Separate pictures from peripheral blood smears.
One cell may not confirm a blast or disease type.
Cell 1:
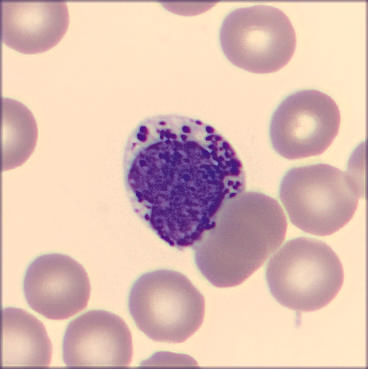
Basophil.
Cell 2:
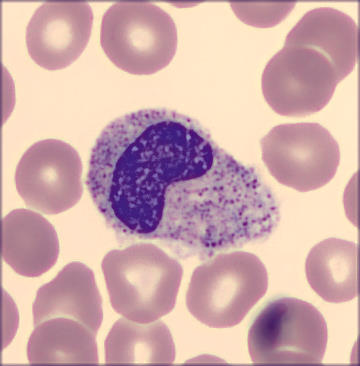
Metamyelocyte.
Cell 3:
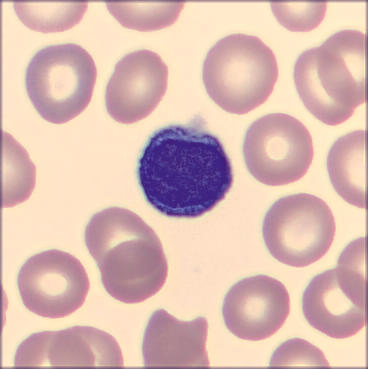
Lymphocyte.
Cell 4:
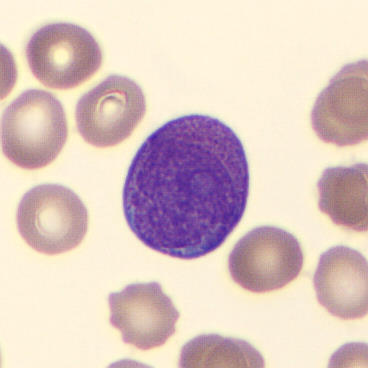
Acute promyelocytic leukemia (AML-M3) cell.
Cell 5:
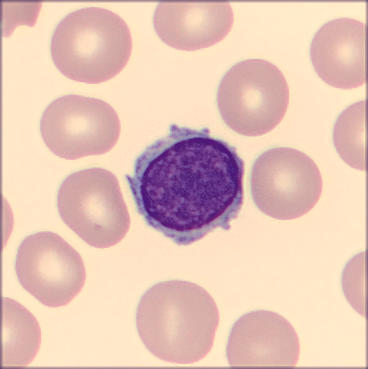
Lymphocyte.
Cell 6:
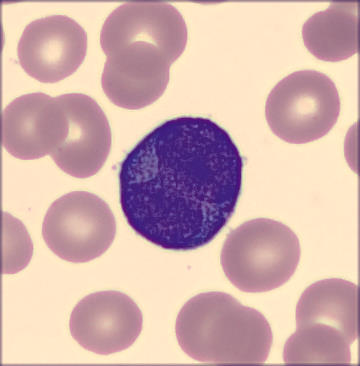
Acute promyelocytic leukemia (AML-M3) cell.
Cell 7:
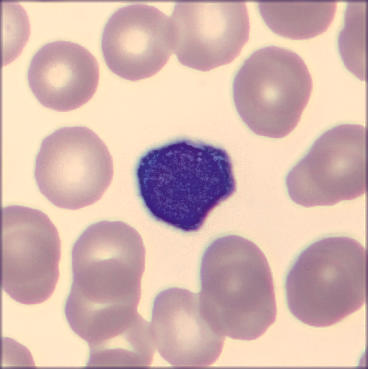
Lymphocyte.
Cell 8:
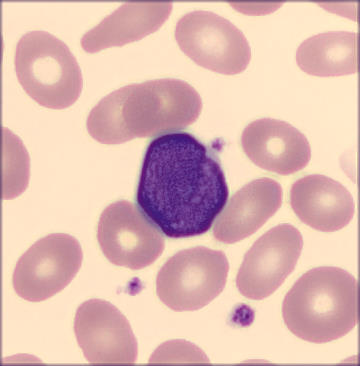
Lymphoblast.